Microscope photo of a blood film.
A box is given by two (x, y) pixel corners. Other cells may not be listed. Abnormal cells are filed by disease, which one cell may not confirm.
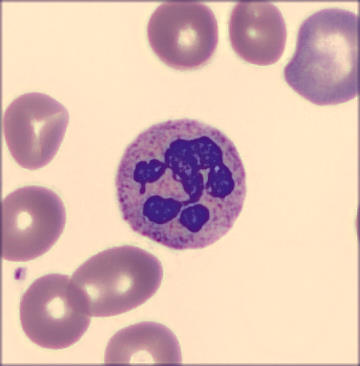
Neutrophil: (113, 117)-(249, 252)